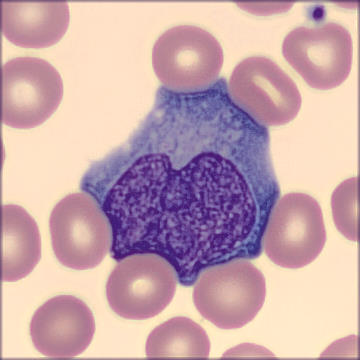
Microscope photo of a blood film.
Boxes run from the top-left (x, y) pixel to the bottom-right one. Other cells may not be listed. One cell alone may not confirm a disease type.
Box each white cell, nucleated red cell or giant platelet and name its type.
Hyperbasophilic/activated lymphocyte: (81, 78) to (281, 287)